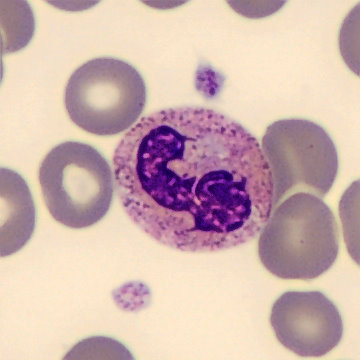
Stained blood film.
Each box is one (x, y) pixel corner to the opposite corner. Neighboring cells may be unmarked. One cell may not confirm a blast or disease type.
(112, 102) to (274, 254): neutrophil